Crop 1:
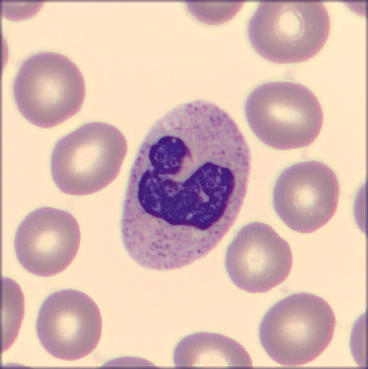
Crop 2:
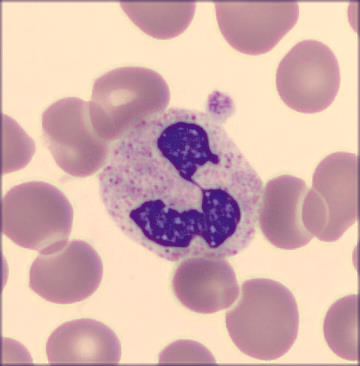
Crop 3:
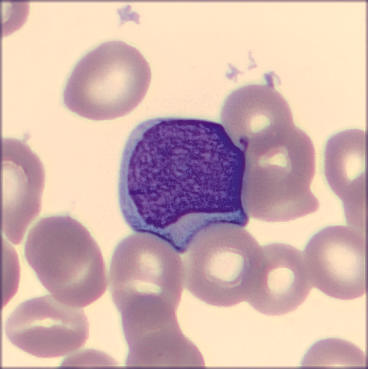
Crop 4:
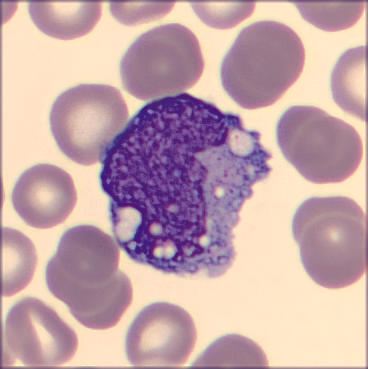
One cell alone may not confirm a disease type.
Separate pictures from peripheral blood smears.
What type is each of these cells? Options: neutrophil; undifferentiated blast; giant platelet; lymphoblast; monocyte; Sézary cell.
Crop 1: neutrophil
Crop 2: neutrophil
Crop 3: undifferentiated blast
Crop 4: monocyte